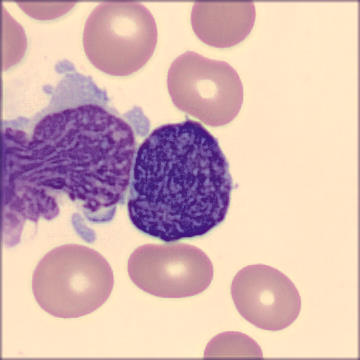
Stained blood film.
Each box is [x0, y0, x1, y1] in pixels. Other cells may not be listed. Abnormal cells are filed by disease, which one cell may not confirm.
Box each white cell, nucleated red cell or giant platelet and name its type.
Lysed cell: [0, 102, 141, 213]
Undifferentiated blast: [126, 118, 235, 242]